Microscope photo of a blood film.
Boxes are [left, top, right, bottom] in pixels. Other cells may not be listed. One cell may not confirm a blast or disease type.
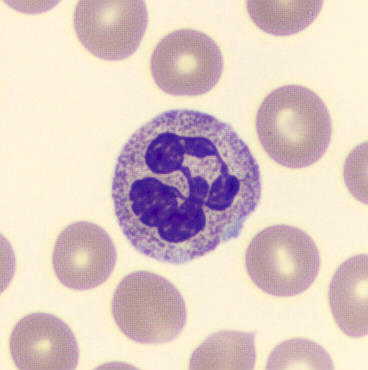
Neutrophil: [109, 106, 264, 267]